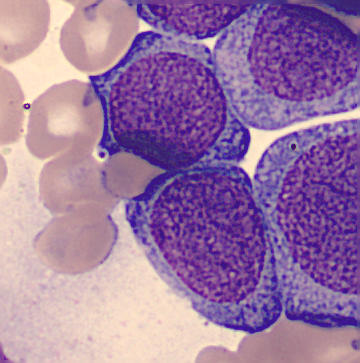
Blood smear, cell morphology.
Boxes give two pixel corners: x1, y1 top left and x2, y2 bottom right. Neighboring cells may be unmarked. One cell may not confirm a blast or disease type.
Monoblast: x1=77 y1=23 x2=259 y2=151
Monoblast: x1=119 y1=167 x2=360 y2=363